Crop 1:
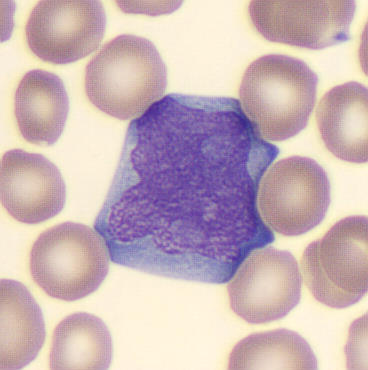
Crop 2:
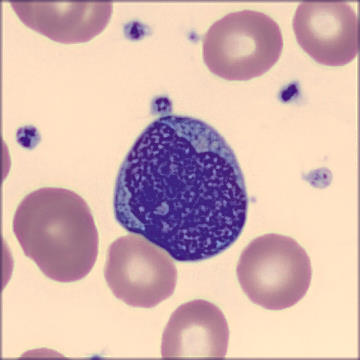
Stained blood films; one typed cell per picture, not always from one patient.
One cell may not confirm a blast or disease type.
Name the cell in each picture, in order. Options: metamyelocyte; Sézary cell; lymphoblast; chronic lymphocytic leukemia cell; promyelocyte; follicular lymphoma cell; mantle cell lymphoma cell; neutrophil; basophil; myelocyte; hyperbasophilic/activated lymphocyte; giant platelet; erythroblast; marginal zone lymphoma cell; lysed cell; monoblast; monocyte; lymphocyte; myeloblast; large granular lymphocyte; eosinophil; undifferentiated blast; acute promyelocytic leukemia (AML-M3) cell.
Crop 1: undifferentiated blast
Crop 2: myeloblast